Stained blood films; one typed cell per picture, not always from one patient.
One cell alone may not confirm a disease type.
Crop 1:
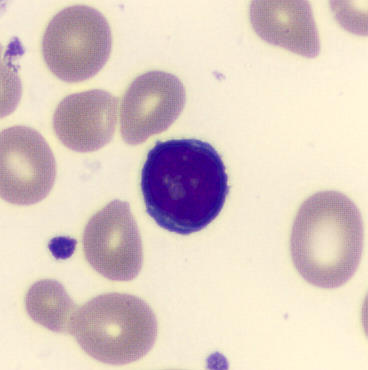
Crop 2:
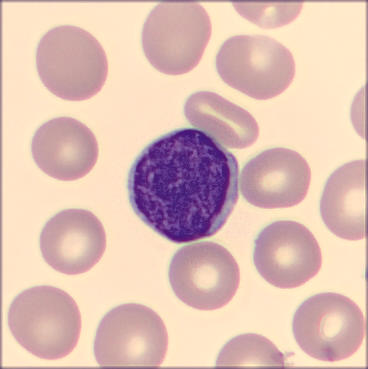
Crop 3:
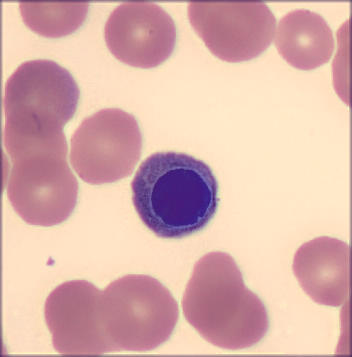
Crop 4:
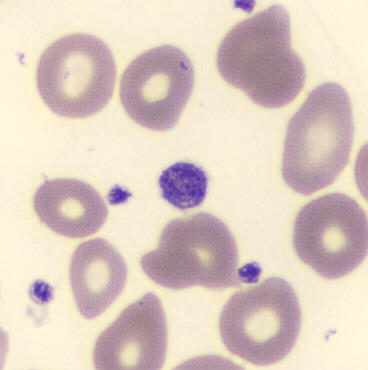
Crop 1: lymphocyte
Crop 2: chronic lymphocytic leukemia cell
Crop 3: erythroblast
Crop 4: giant platelet